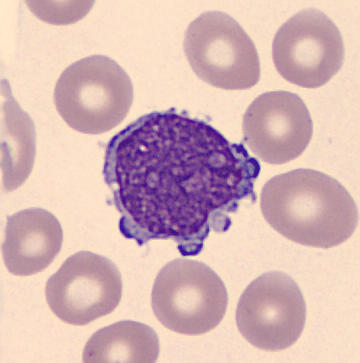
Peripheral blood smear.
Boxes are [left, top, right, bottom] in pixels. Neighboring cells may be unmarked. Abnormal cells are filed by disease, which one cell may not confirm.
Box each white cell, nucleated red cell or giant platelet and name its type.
Lymphoblast: [101, 104, 256, 254]